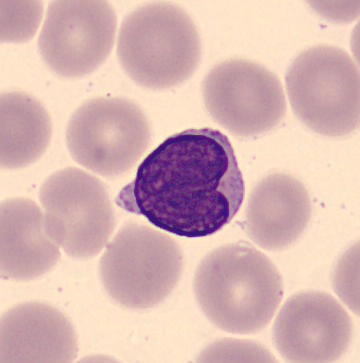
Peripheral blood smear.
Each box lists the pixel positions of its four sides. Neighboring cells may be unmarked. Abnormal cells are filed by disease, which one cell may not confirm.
left=124, top=125, right=245, bottom=239: Sézary cell